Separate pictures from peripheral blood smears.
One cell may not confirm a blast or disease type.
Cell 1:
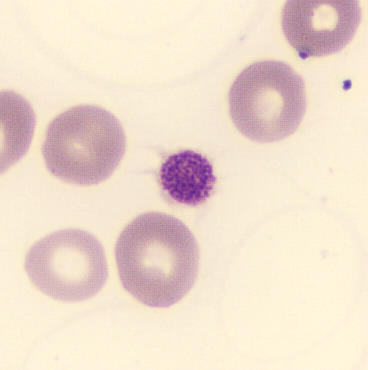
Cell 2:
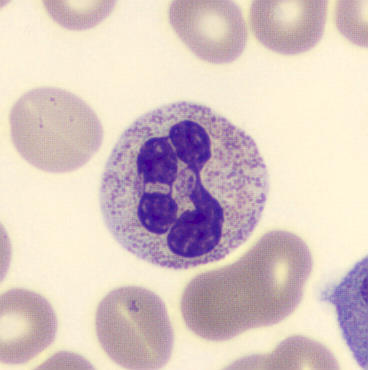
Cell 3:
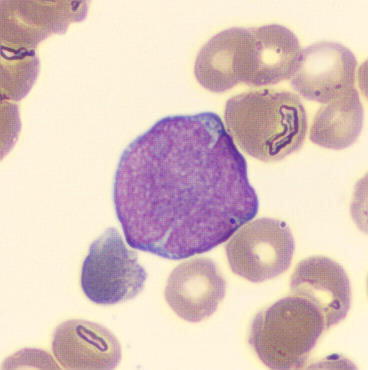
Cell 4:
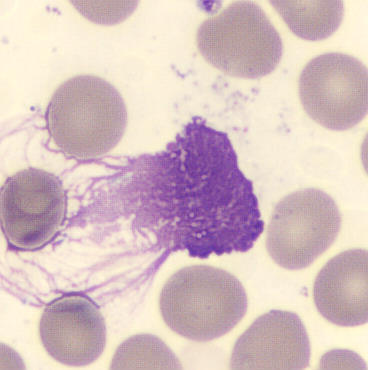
Cell 1: giant platelet
Cell 2: neutrophil
Cell 3: acute promyelocytic leukemia (AML-M3) cell
Cell 4: lysed cell